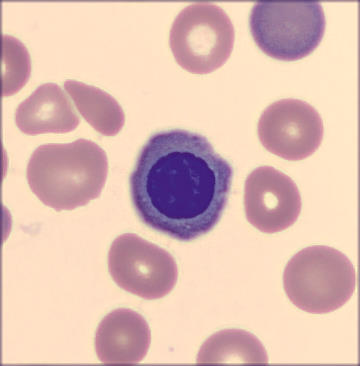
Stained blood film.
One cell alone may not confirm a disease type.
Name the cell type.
The cell is an erythroblast.